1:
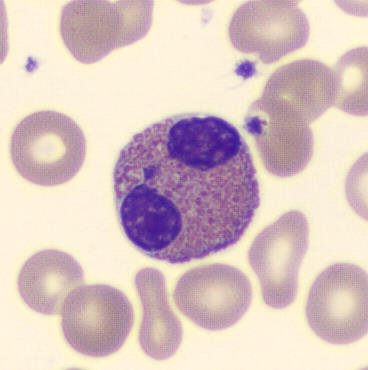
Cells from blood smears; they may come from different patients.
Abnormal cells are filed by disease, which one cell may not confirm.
Eosinophil.
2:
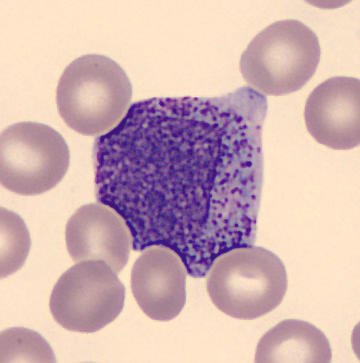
Promyelocyte.
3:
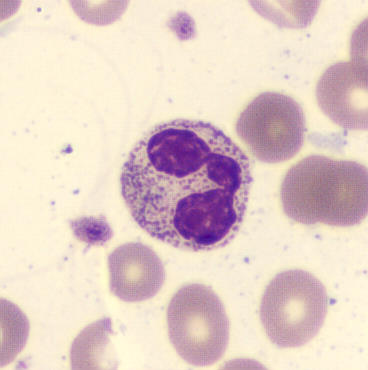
Neutrophil.
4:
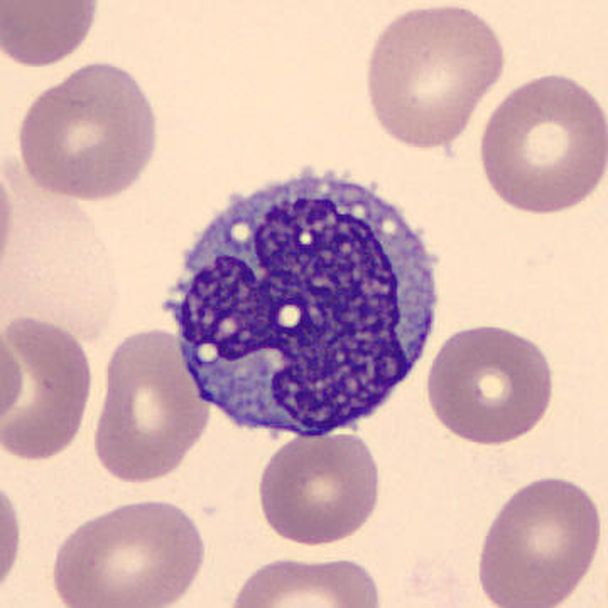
Monocyte.